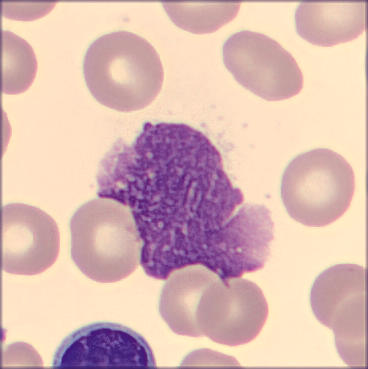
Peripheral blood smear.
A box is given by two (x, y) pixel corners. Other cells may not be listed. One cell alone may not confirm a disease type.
(94, 119)-(266, 285): lysed cell